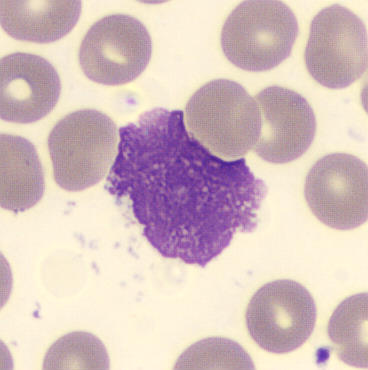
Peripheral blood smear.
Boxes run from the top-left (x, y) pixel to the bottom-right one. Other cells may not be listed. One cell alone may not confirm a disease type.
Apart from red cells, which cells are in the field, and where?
Lysed cell: (102, 109) to (266, 268)